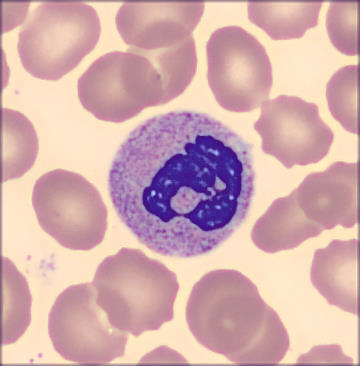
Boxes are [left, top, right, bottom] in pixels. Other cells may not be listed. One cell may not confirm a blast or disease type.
Blood smear, cell morphology.
Neutrophil: [106, 109, 257, 261]